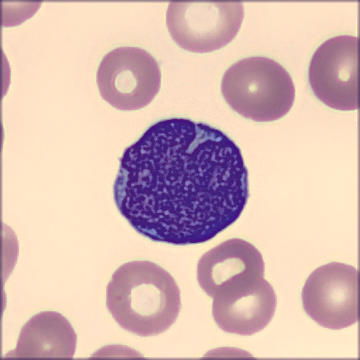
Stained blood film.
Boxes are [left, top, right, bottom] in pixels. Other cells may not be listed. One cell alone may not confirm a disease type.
Undifferentiated blast: [112, 115, 251, 247]